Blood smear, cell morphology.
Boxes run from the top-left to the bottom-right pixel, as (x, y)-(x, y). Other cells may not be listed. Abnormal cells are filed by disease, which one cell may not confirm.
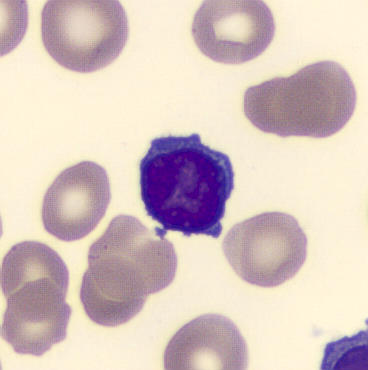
Lymphocyte: (137, 130)-(236, 239)